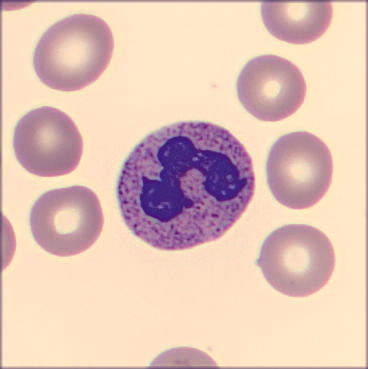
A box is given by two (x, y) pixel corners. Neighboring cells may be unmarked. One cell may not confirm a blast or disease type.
Stained blood film.
Neutrophil: (114, 117)-(257, 253)